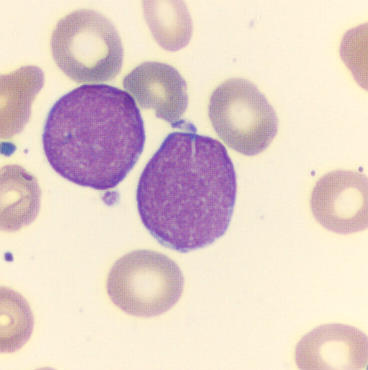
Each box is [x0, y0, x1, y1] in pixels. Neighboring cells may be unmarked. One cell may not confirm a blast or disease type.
Microscope photo of a blood film.
[42, 82, 147, 189]: lymphoblast
[134, 124, 239, 255]: lymphoblast